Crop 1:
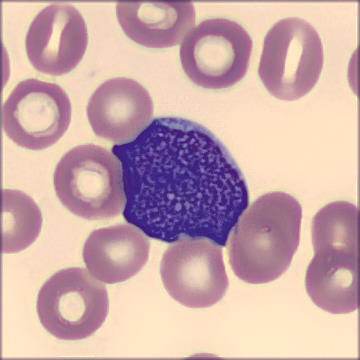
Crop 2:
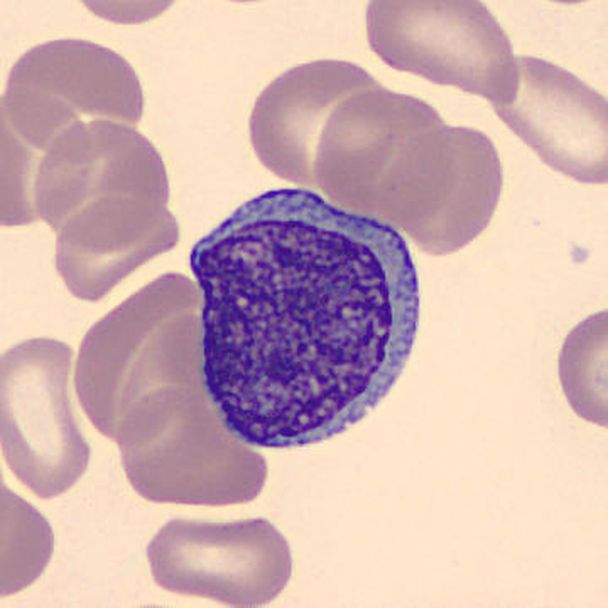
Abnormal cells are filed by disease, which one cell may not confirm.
Stained blood films; one typed cell per picture, not always from one patient.
Crop 1: myeloblast
Crop 2: monoblast